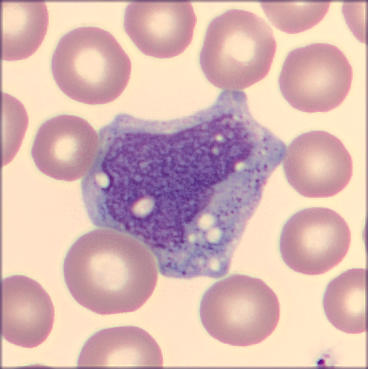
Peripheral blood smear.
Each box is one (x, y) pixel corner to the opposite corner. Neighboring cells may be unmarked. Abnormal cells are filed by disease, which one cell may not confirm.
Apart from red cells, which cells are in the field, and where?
Monocyte: (79, 94) to (286, 281)